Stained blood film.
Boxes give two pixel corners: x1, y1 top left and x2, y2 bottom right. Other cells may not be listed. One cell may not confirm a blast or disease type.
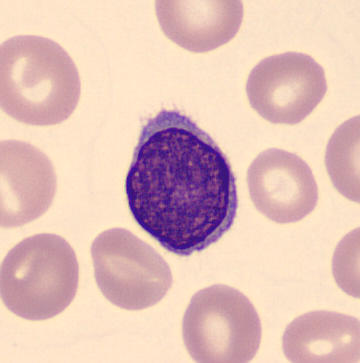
Marginal zone lymphoma cell: x1=123 y1=109 x2=239 y2=255